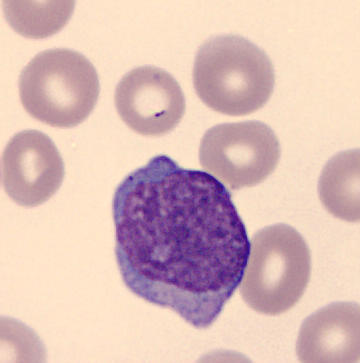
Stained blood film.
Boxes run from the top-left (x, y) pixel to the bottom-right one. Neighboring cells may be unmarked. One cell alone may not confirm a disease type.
Lymphoblast: (107, 154) to (252, 328)